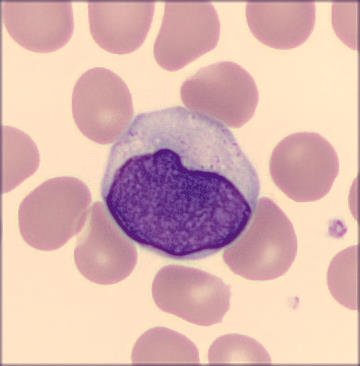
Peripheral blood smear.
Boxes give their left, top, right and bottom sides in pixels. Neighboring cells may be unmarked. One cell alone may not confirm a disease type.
left=99, top=104, right=258, bottom=260: hyperbasophilic/activated lymphocyte